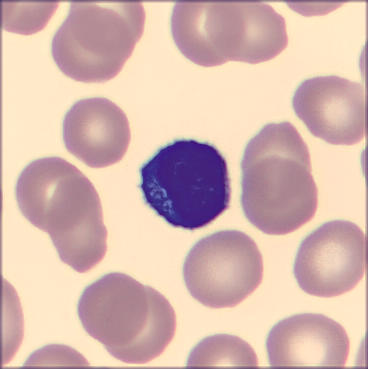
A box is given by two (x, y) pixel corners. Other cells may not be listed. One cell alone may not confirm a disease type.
Stained blood film.
Lymphocyte: (136, 136)-(231, 231)